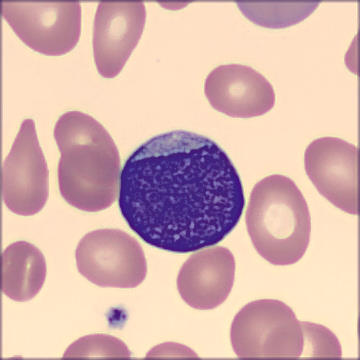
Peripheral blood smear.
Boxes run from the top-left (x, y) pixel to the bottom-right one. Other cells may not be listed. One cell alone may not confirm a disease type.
Undifferentiated blast: (118, 128) to (245, 254)